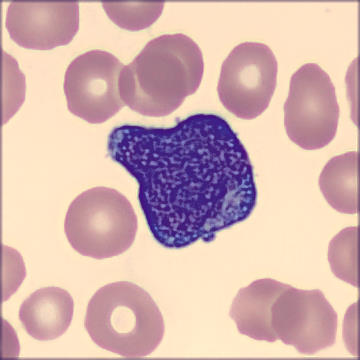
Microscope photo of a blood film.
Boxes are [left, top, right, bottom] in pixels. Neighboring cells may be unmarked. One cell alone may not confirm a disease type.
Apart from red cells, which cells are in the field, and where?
Lymphoblast: [108, 111, 259, 251]